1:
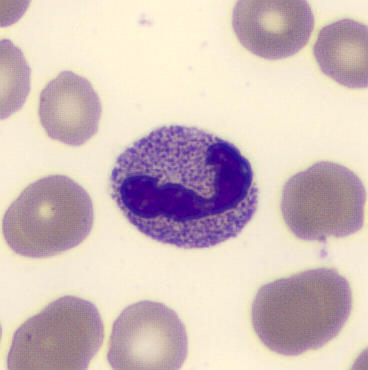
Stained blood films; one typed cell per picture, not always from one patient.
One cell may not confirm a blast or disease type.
Neutrophil.
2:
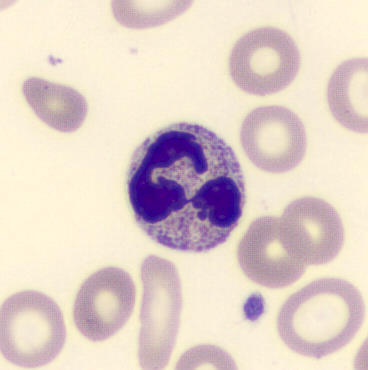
Neutrophil.